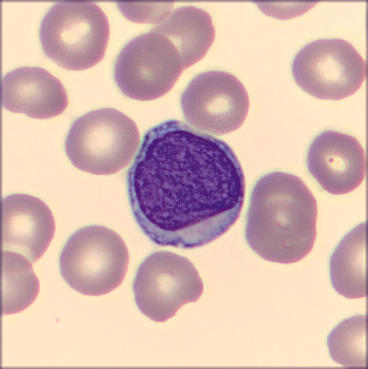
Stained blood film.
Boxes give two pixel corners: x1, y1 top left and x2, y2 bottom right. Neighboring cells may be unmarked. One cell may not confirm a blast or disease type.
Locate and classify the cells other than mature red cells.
Undifferentiated blast: x1=125 y1=119 x2=246 y2=249